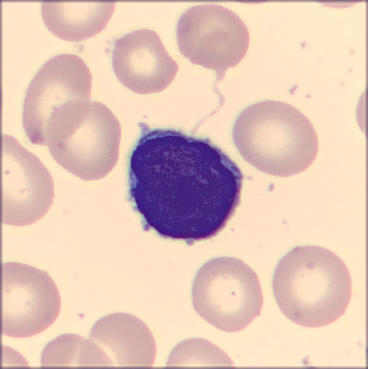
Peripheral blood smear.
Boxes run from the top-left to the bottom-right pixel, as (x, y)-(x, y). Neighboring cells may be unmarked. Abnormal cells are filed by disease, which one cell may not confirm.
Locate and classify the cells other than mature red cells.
Sézary cell: (126, 126)-(242, 241)